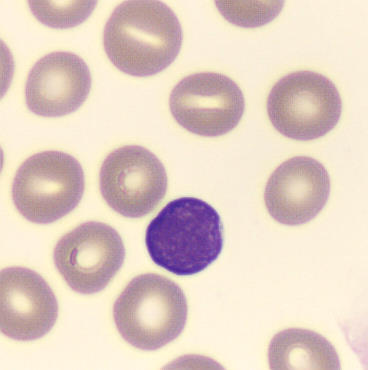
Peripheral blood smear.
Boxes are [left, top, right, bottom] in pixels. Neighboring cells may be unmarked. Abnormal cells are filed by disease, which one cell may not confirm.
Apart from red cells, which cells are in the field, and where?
Follicular lymphoma cell: [142, 194, 226, 276]